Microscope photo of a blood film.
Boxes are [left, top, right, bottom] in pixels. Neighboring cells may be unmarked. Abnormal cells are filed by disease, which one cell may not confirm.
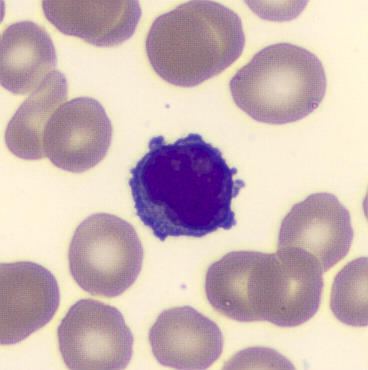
Lymphocyte: [127, 130, 243, 241]